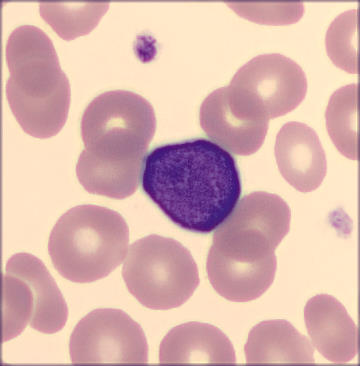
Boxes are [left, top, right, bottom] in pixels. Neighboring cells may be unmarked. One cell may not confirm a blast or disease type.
Microscope photo of a blood film.
[142, 136, 239, 233]: lymphoblast